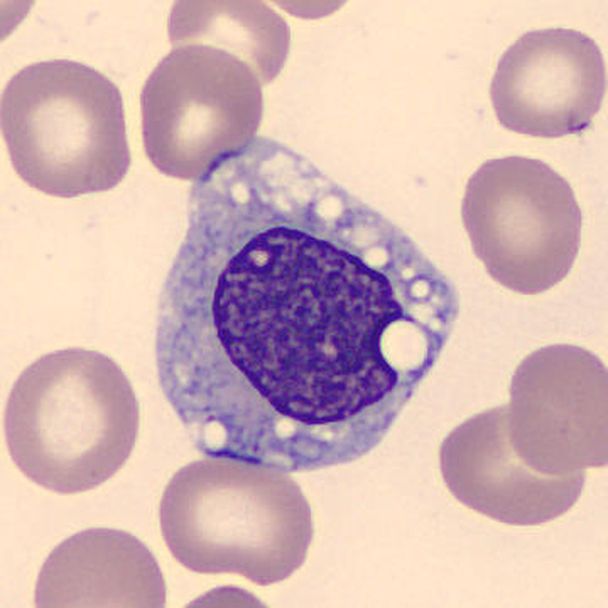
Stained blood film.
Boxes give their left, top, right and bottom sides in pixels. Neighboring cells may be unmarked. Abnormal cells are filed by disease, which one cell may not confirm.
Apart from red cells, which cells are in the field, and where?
Monocyte: left=150, top=133, right=448, bottom=482